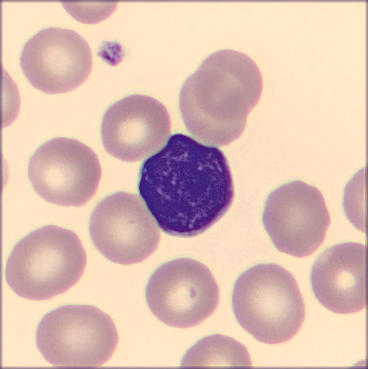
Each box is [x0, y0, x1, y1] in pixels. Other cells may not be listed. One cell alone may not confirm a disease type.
Blood smear, cell morphology.
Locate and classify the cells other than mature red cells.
Chronic lymphocytic leukemia cell: [136, 132, 234, 237]